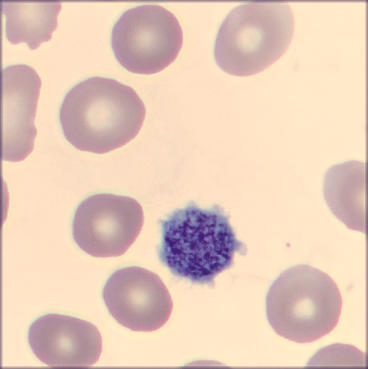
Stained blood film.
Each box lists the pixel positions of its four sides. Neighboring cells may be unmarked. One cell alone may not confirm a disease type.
left=155, top=201, right=242, bottom=285: giant platelet